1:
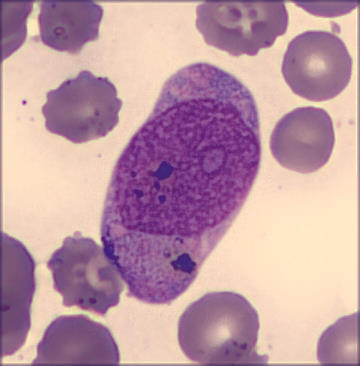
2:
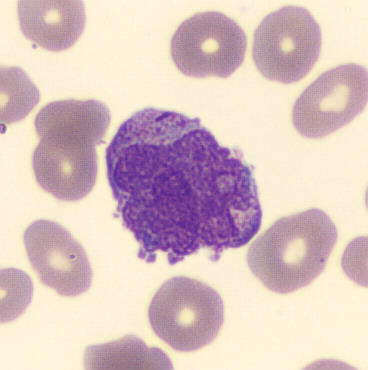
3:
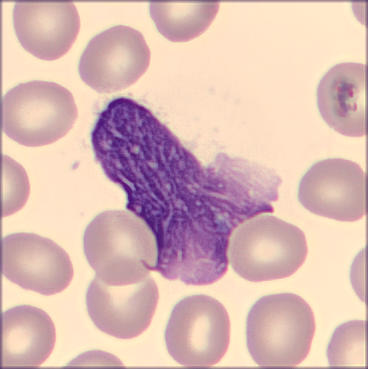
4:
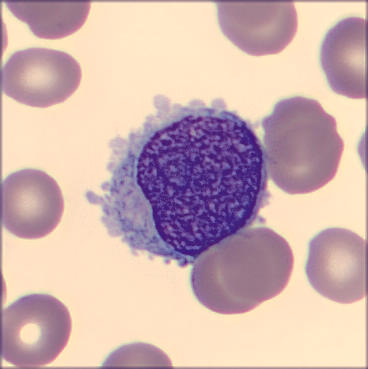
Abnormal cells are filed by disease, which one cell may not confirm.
Separate pictures from peripheral blood smears.
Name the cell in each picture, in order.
1: acute promyelocytic leukemia (AML-M3) cell
2: acute promyelocytic leukemia (AML-M3) cell
3: lysed cell
4: lymphoblast